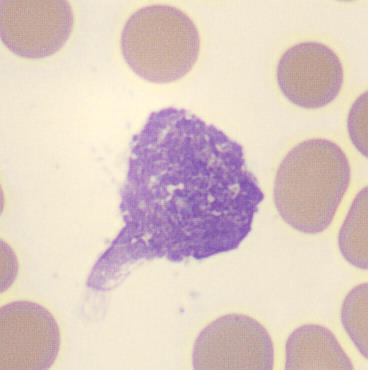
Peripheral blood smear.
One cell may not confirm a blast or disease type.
Cell type: lysed cell.